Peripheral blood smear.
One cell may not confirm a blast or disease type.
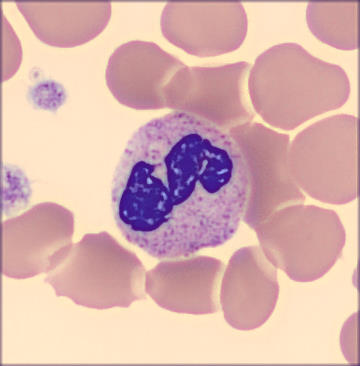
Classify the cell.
The cell is a neutrophil.